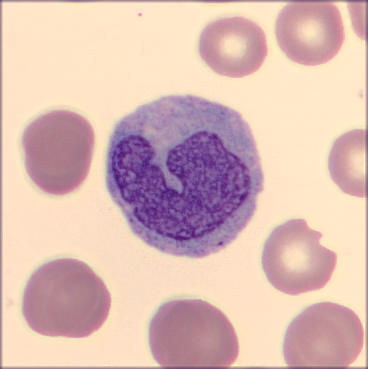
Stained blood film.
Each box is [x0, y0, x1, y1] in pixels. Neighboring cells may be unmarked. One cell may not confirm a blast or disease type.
Monocyte: [102, 92, 263, 259]